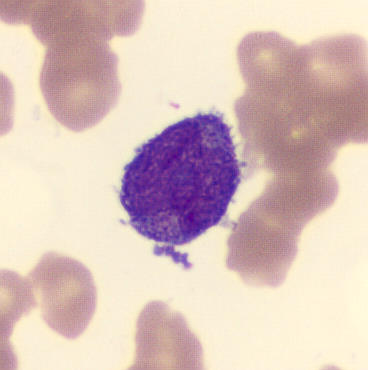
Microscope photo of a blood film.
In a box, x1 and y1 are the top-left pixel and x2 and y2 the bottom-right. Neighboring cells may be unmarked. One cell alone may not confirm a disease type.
x1=116 y1=107 x2=242 y2=246: acute promyelocytic leukemia (AML-M3) cell